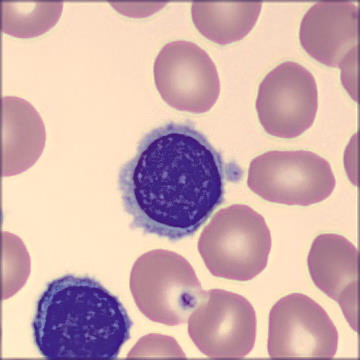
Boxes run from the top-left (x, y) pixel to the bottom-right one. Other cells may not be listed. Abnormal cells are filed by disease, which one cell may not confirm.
Stained blood film.
Chronic lymphocytic leukemia cell: (32, 271) to (131, 358)
Chronic lymphocytic leukemia cell: (118, 120) to (224, 241)